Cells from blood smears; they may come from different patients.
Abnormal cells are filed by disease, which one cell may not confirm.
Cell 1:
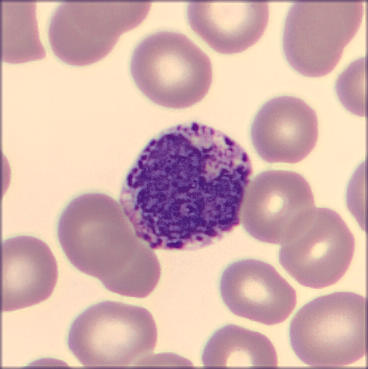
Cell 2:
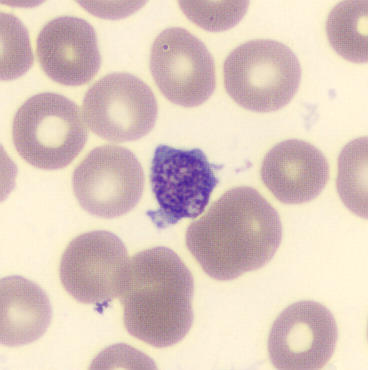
Cell 1: basophil
Cell 2: giant platelet